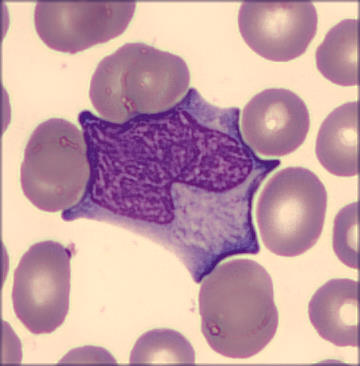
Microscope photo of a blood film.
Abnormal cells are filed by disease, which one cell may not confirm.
Classified as a hyperbasophilic/activated lymphocyte.